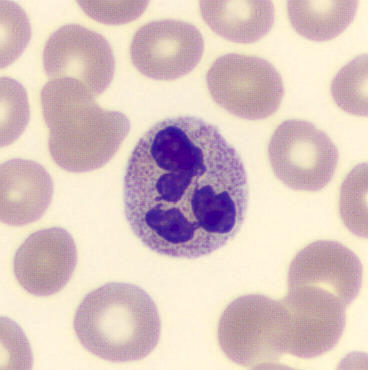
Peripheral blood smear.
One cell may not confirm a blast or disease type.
This is a neutrophil.